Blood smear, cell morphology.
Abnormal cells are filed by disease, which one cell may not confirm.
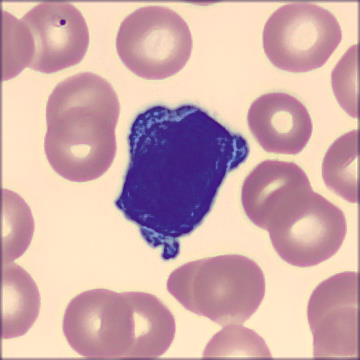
Sézary cell.